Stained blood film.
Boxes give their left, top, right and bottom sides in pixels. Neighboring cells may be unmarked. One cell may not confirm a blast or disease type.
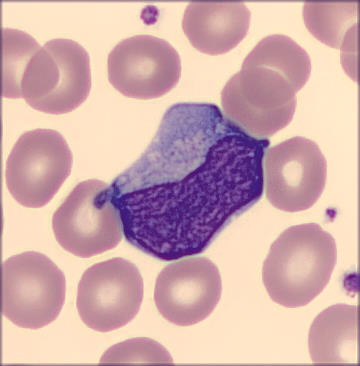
Hyperbasophilic/activated lymphocyte: left=107, top=101, right=268, bottom=262